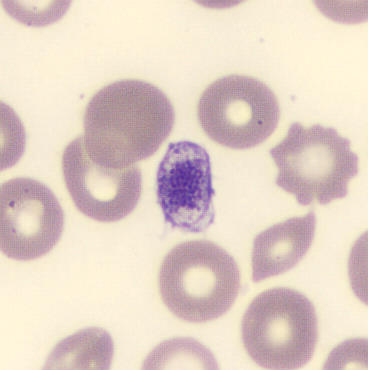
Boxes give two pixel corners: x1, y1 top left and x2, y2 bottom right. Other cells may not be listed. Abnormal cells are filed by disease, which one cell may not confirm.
Stained blood film.
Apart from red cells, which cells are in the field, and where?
Giant platelet: x1=153 y1=141 x2=218 y2=233